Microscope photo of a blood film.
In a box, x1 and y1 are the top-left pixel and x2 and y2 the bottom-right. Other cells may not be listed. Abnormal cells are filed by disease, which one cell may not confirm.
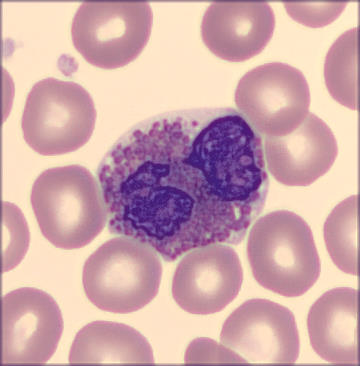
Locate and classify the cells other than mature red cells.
Eosinophil: x1=95 y1=104 x2=269 y2=263